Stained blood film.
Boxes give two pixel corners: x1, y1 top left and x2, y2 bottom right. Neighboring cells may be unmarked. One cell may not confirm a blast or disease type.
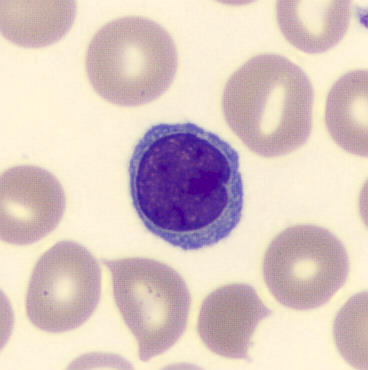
Lymphocyte: x1=126 y1=117 x2=247 y2=251